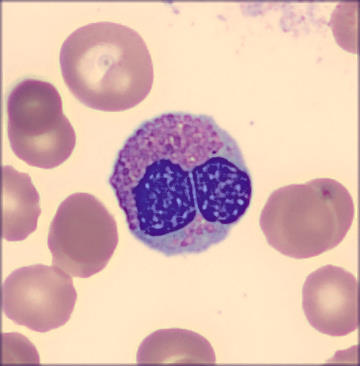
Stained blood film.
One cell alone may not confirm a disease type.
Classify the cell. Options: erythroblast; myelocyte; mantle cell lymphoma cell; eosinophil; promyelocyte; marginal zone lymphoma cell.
Eosinophil.